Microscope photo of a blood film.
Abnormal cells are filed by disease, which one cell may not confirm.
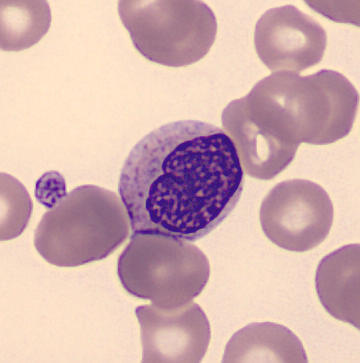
The cell is a metamyelocyte.